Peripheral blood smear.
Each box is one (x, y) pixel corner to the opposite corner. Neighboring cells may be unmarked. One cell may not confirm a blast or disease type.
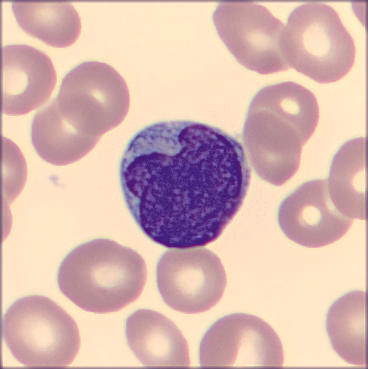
(117, 116) to (250, 251): lymphoblast